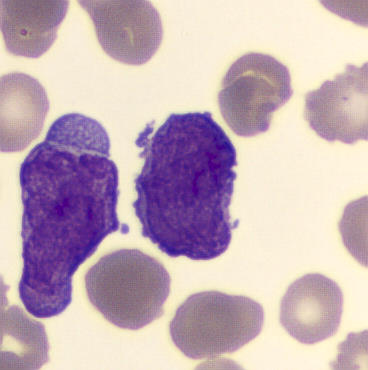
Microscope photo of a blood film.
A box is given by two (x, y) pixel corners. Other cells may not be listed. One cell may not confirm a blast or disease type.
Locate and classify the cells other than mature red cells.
Acute promyelocytic leukemia (AML-M3) cell: (16, 109)-(121, 319)
Acute promyelocytic leukemia (AML-M3) cell: (131, 109)-(241, 261)